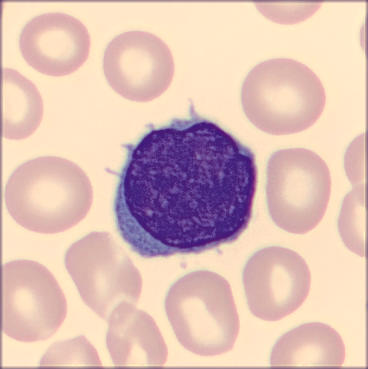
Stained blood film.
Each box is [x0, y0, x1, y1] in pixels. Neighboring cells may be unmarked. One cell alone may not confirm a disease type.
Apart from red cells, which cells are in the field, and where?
Sézary cell: [112, 113, 259, 260]